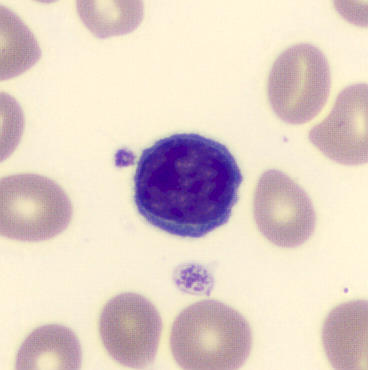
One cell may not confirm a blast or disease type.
Blood smear, cell morphology.
Lymphocyte.